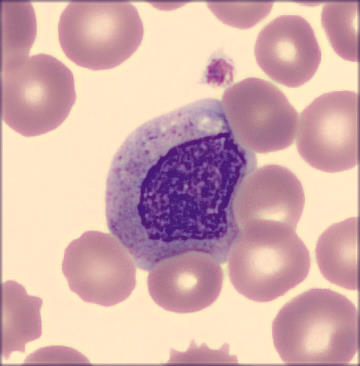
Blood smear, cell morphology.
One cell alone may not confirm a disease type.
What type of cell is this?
The cell is a myelocyte.